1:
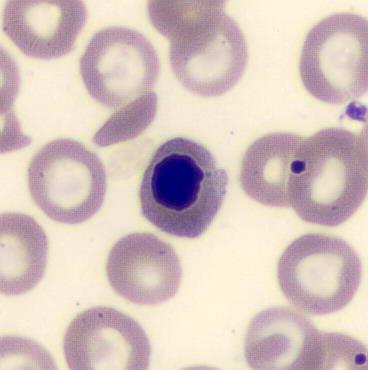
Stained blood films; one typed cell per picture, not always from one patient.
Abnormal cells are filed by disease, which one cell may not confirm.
Erythroblast.
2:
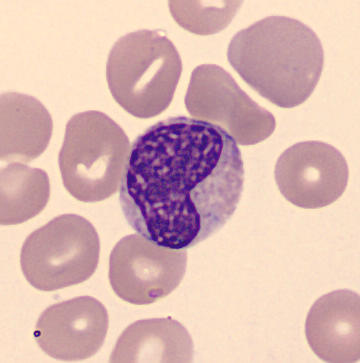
Metamyelocyte.
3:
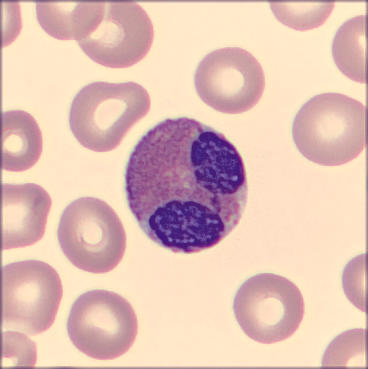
Eosinophil.